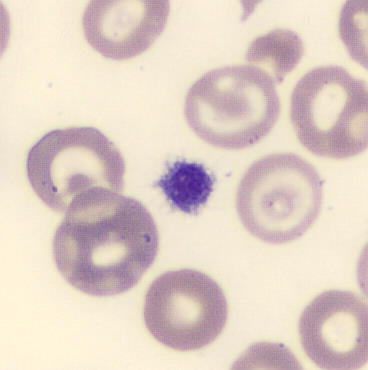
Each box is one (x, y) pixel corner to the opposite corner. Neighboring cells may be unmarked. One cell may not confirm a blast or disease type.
Blood smear, cell morphology.
Giant platelet: (149, 145) to (214, 222)